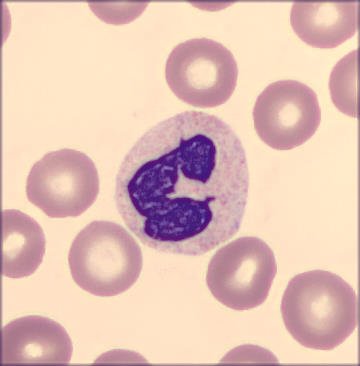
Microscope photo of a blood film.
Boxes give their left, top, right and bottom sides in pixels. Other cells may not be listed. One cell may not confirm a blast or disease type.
left=114, top=109, right=251, bottom=259: neutrophil